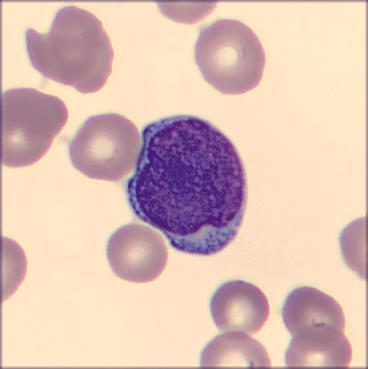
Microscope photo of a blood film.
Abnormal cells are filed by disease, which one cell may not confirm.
Cell type: myeloblast.